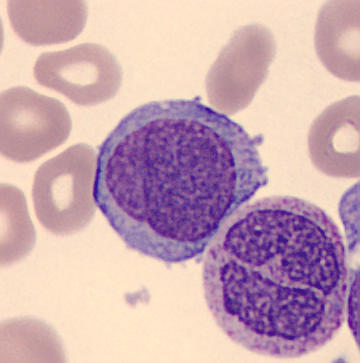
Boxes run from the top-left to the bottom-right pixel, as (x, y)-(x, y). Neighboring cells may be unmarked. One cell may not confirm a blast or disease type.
Blood smear, cell morphology.
(93, 95)-(265, 264): monoblast